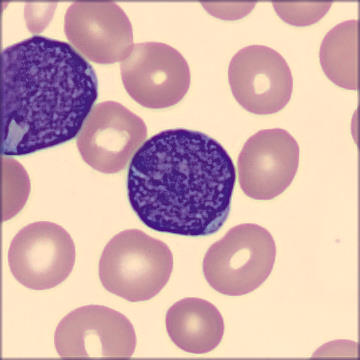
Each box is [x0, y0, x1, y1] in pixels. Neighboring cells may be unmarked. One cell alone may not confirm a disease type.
Stained blood film.
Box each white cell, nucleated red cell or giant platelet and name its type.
Undifferentiated blast: [0, 34, 99, 156]
Undifferentiated blast: [125, 126, 236, 238]